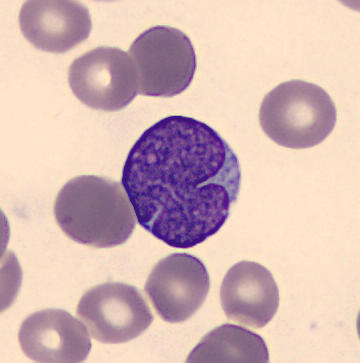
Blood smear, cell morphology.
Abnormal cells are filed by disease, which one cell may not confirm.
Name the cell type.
Lymphoblast.